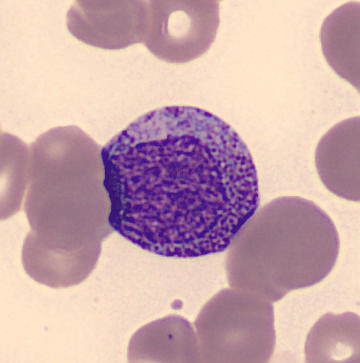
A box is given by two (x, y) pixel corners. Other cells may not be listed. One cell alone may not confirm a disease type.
Stained blood film.
Promyelocyte: (99, 100)-(259, 259)